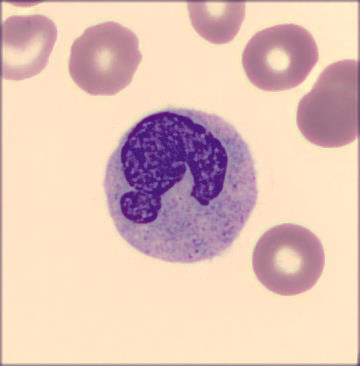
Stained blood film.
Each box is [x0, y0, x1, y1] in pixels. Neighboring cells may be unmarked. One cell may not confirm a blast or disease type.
Monocyte: [102, 106, 258, 265]